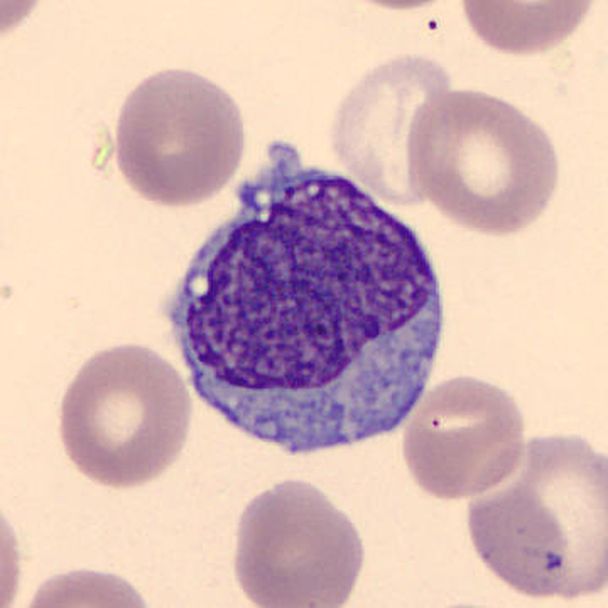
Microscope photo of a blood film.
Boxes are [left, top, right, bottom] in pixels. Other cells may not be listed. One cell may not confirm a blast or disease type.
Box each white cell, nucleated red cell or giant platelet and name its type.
Monoblast: [165, 148, 449, 459]